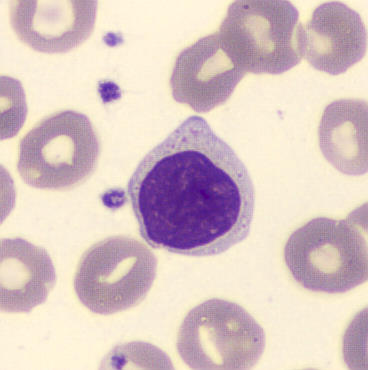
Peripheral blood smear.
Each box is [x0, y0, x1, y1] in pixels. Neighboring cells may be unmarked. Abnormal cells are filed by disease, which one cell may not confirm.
[128, 116, 258, 260]: large granular lymphocyte